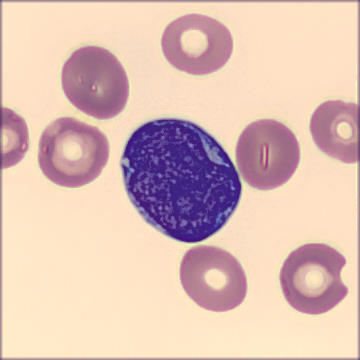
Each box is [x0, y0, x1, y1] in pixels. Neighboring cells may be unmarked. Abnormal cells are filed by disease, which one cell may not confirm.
Blood smear, cell morphology.
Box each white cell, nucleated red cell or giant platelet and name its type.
Lymphoblast: [119, 115, 243, 243]